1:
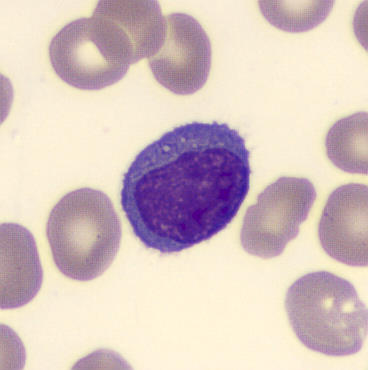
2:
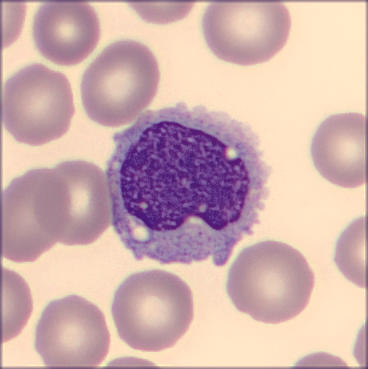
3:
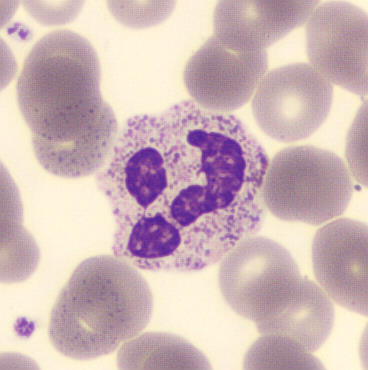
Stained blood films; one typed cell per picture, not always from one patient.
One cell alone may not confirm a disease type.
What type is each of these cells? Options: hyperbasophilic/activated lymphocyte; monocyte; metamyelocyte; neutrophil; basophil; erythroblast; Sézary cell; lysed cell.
1: hyperbasophilic/activated lymphocyte
2: monocyte
3: neutrophil